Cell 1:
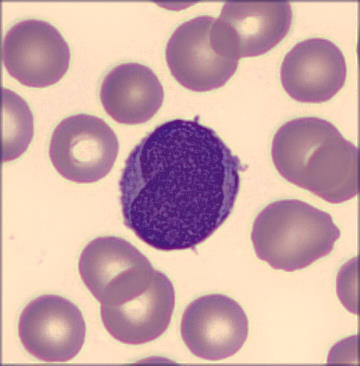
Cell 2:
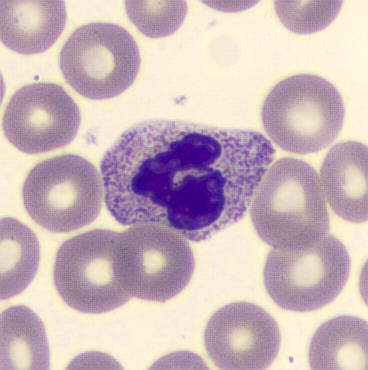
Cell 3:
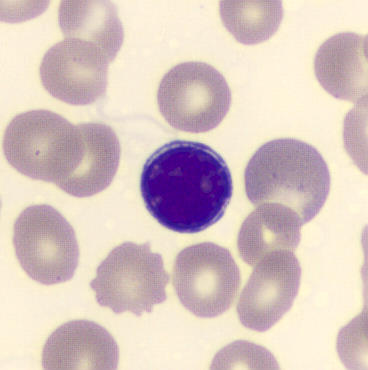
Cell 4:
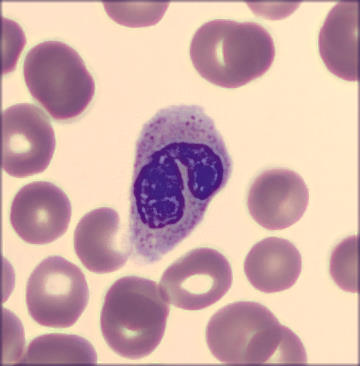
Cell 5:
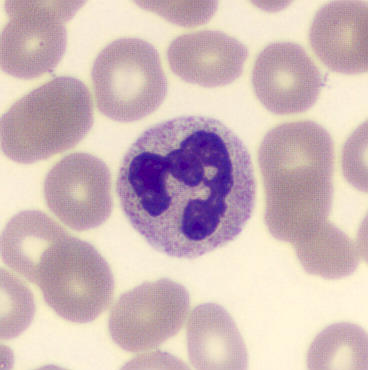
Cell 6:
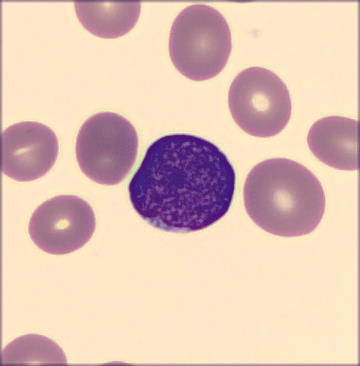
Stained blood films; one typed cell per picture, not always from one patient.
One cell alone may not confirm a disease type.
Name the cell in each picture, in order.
Cell 1: acute promyelocytic leukemia (AML-M3) cell
Cell 2: neutrophil
Cell 3: chronic lymphocytic leukemia cell
Cell 4: neutrophil
Cell 5: neutrophil
Cell 6: follicular lymphoma cell